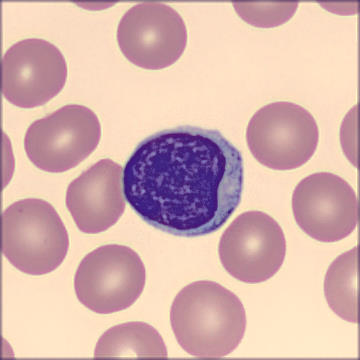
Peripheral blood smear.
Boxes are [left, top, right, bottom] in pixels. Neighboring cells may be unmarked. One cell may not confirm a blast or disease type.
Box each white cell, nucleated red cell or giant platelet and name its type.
Chronic lymphocytic leukemia cell: [122, 122, 245, 239]